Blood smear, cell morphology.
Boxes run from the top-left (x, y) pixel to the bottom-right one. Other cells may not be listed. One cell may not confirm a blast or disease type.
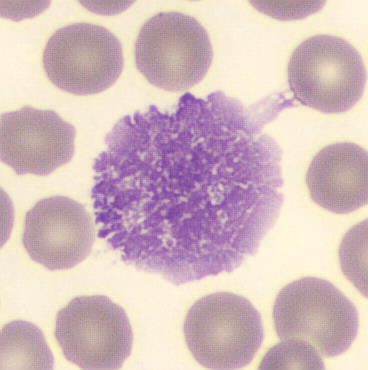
(88, 89) to (281, 288): lysed cell